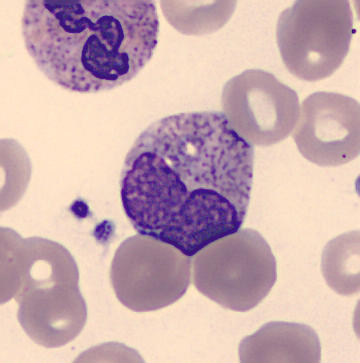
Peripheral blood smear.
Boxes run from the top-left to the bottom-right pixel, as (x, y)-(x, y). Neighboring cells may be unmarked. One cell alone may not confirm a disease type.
(118, 108)-(256, 258): metamyelocyte